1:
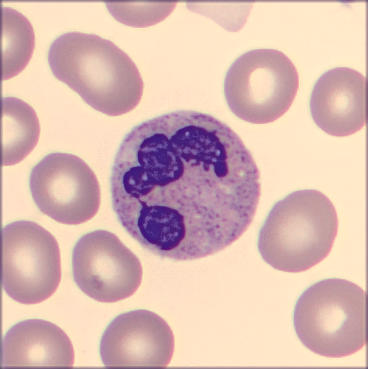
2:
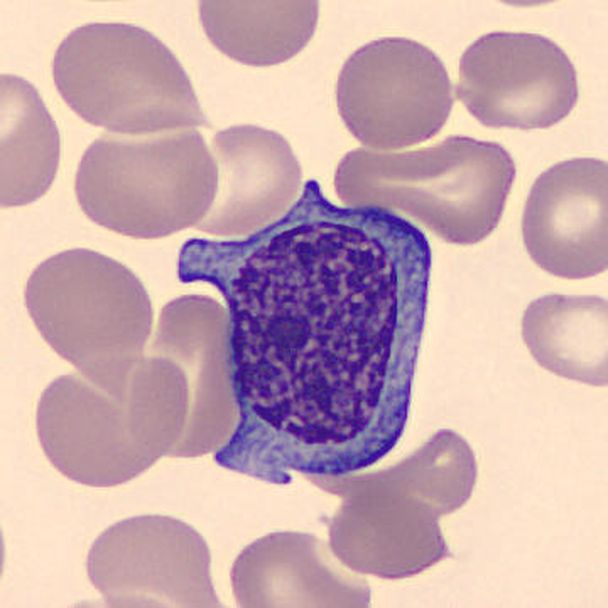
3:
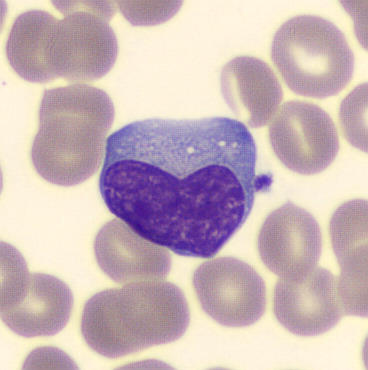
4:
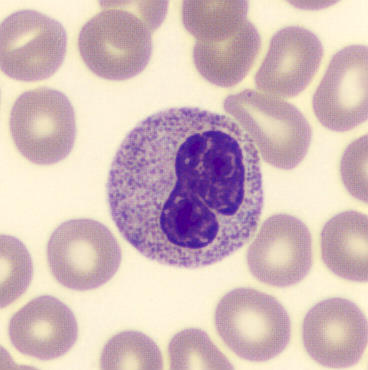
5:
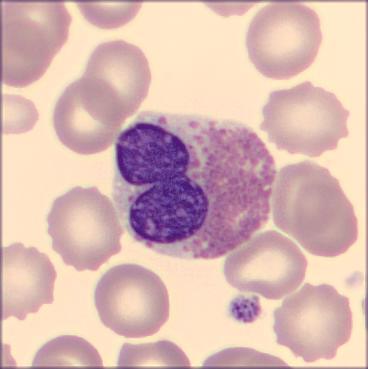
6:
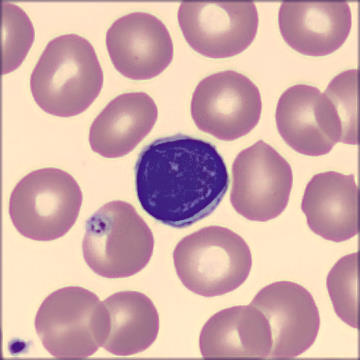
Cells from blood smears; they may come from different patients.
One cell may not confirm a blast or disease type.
1: neutrophil
2: monoblast
3: hyperbasophilic/activated lymphocyte
4: neutrophil
5: eosinophil
6: chronic lymphocytic leukemia cell